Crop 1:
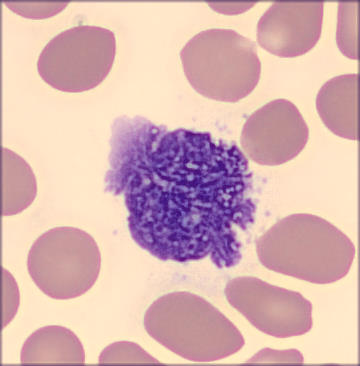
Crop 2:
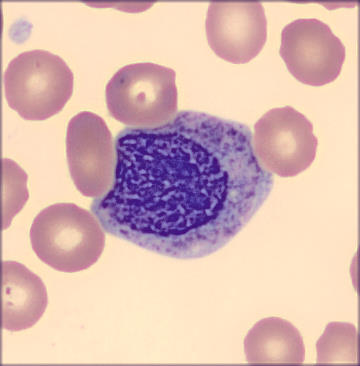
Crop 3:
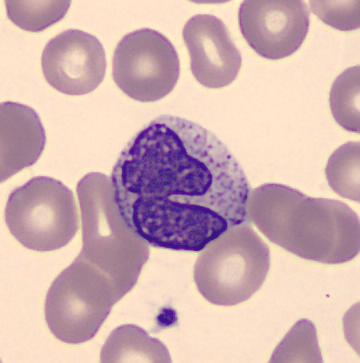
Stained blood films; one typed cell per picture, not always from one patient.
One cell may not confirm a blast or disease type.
Crop 1: lysed cell
Crop 2: myelocyte
Crop 3: metamyelocyte